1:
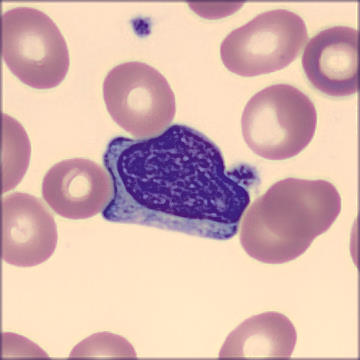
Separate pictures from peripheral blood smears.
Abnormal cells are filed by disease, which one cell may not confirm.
Undifferentiated blast.
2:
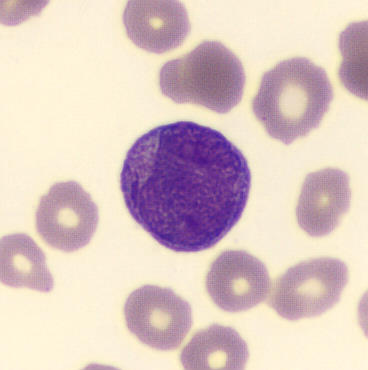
Acute promyelocytic leukemia (AML-M3) cell.
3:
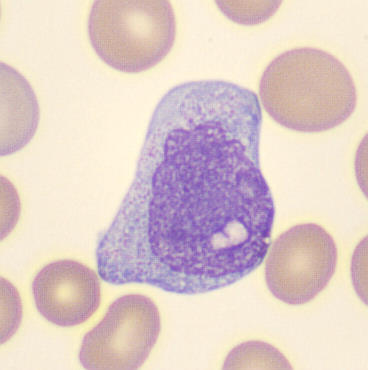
Monocyte.
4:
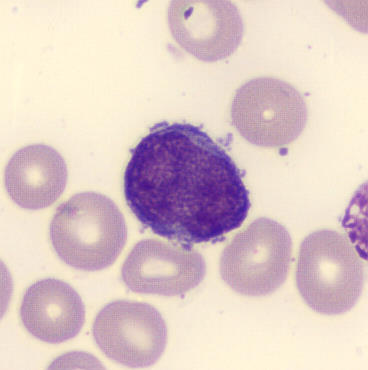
Lymphoblast.